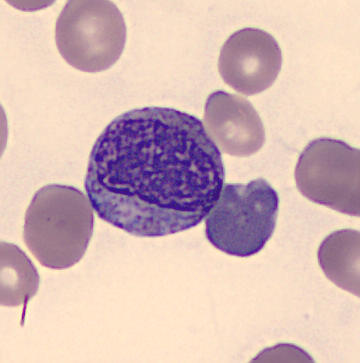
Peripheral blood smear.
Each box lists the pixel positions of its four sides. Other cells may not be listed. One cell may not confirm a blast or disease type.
Myelocyte: left=81, top=102, right=224, bottom=239